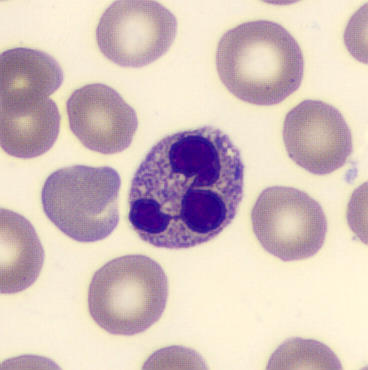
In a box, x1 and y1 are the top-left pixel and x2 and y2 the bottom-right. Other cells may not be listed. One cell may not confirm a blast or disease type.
Blood smear, cell morphology.
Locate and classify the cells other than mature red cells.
Neutrophil: x1=125 y1=122 x2=247 y2=252